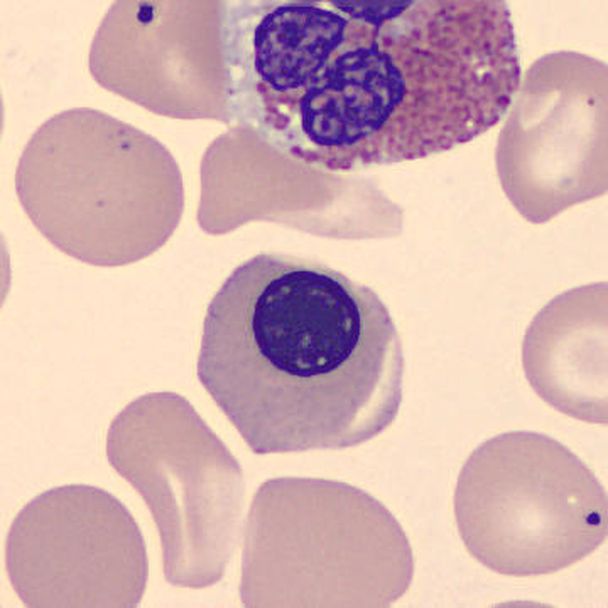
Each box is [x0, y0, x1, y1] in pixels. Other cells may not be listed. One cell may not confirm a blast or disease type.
Microscope photo of a blood film.
Erythroblast: [198, 250, 402, 459]